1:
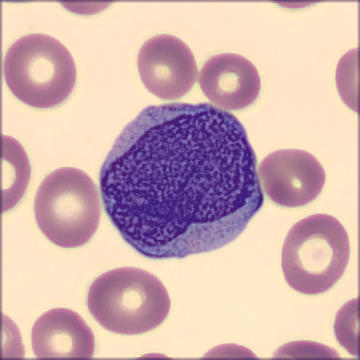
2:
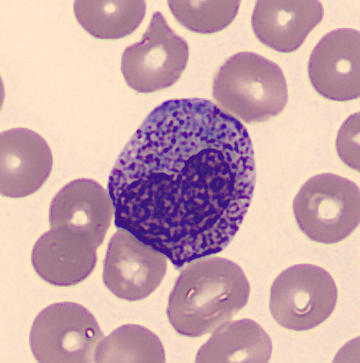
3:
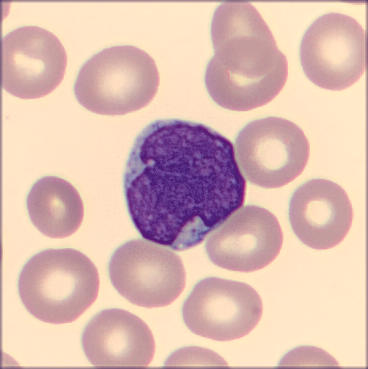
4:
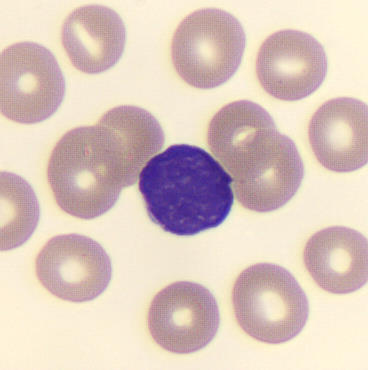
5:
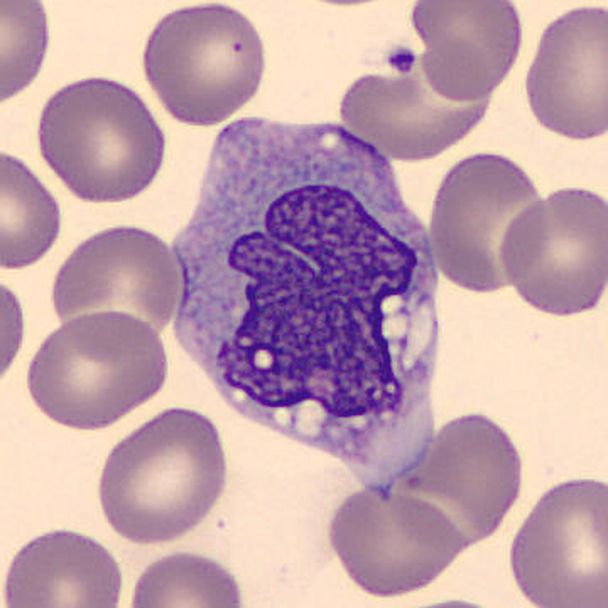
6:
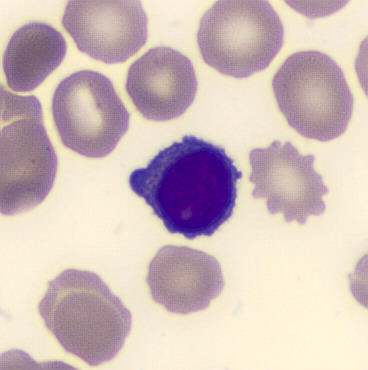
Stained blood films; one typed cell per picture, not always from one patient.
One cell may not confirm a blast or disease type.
1: acute promyelocytic leukemia (AML-M3) cell
2: myelocyte
3: lymphoblast
4: lymphoblast
5: monocyte
6: lymphocyte